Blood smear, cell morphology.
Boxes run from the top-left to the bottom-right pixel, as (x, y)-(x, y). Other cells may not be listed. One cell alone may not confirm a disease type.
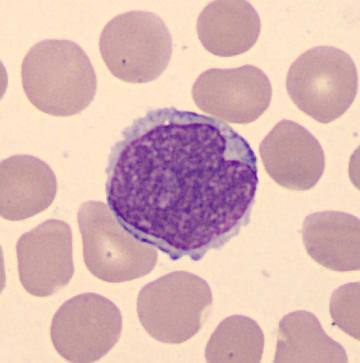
(103, 105)-(260, 261): mantle cell lymphoma cell